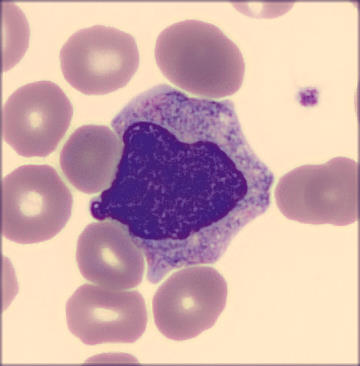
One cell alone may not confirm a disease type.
Microscope photo of a blood film.
Cell type: myelocyte.